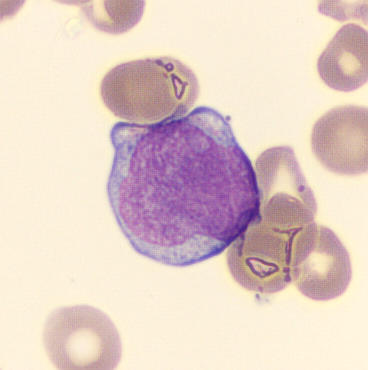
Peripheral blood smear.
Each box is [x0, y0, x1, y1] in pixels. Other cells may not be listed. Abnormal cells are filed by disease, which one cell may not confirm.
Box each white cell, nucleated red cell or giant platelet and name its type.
Acute promyelocytic leukemia (AML-M3) cell: [101, 105, 261, 270]